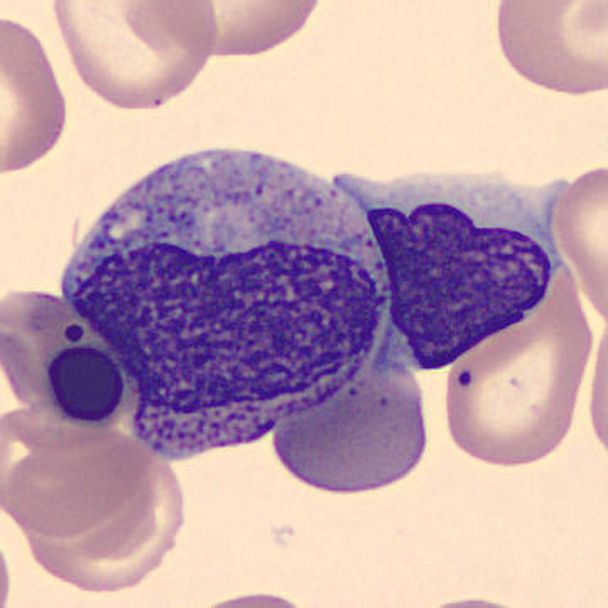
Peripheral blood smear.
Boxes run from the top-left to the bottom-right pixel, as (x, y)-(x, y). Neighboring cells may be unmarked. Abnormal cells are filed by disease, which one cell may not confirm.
Erythroblast: (1, 296)-(127, 440)